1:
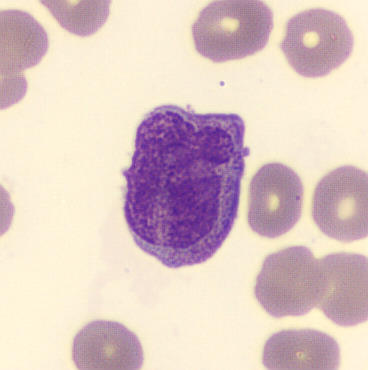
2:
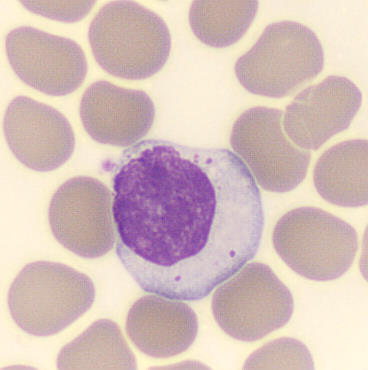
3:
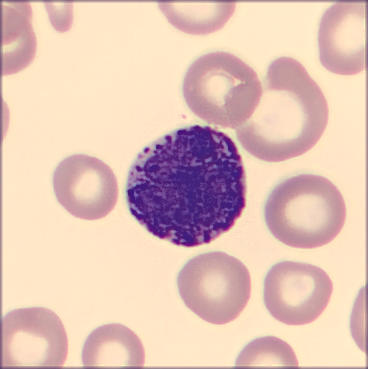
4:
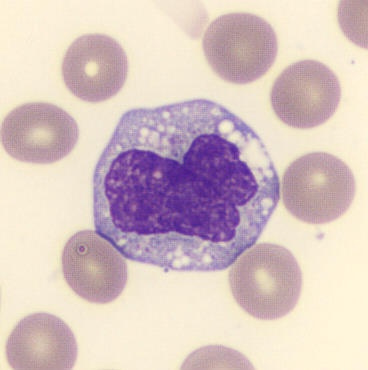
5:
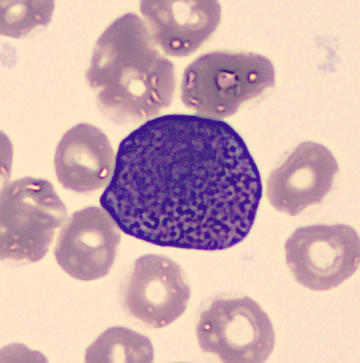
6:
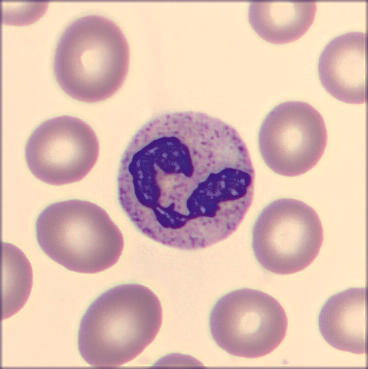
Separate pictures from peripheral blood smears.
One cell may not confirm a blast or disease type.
1: acute promyelocytic leukemia (AML-M3) cell
2: large granular lymphocyte
3: basophil
4: monocyte
5: acute promyelocytic leukemia (AML-M3) cell
6: neutrophil